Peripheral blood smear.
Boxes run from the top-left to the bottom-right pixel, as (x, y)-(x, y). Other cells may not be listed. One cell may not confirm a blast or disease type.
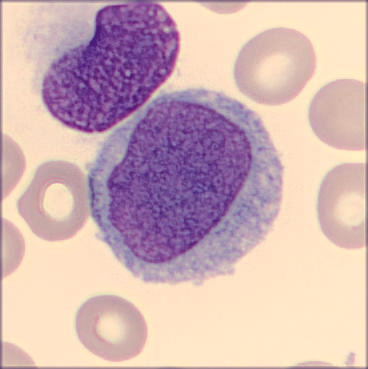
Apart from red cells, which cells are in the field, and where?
Monoblast: (35, 0)-(168, 133)
Monoblast: (87, 86)-(281, 288)